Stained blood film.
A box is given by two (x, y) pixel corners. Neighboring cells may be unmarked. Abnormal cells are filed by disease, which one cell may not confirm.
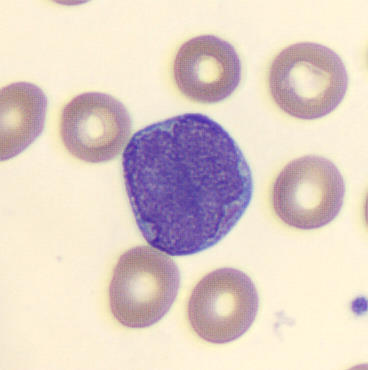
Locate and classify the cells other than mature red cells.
Myeloblast: (119, 108)-(258, 259)